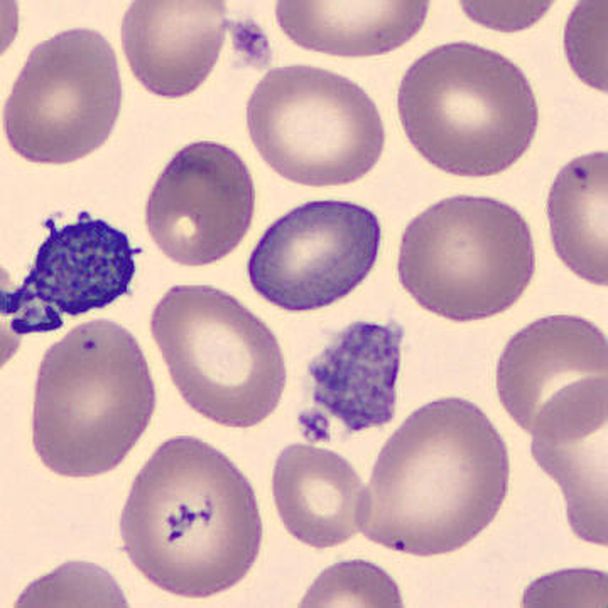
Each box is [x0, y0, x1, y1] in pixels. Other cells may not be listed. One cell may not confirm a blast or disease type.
Microscope photo of a blood film.
Giant platelet: [4, 208, 139, 333]
Giant platelet: [298, 321, 405, 439]